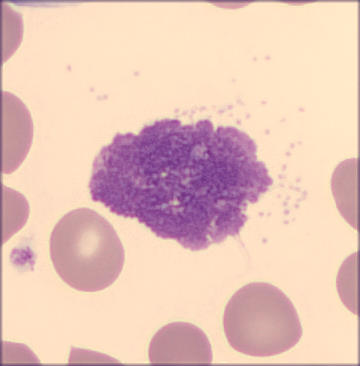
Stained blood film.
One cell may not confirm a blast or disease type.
This is a lysed cell.